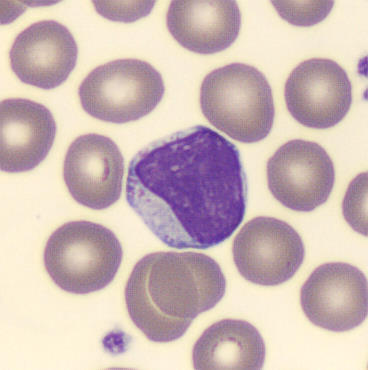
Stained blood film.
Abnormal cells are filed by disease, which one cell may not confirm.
Cell type: large granular lymphocyte.